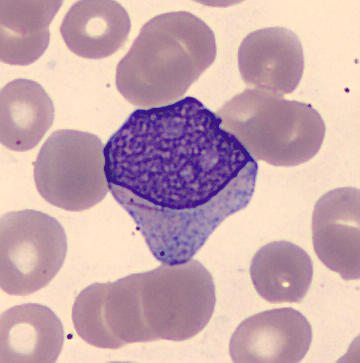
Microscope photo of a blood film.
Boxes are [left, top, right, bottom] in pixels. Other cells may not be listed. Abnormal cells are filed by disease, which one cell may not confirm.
Myeloblast: [100, 94, 258, 265]